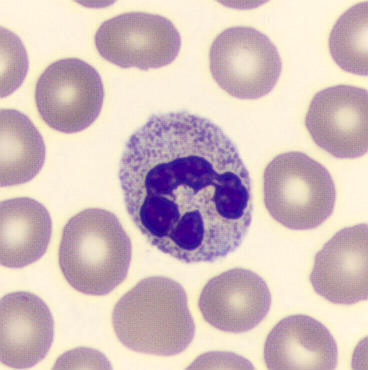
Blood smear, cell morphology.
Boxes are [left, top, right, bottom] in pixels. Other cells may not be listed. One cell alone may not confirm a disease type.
[116, 108, 257, 267]: neutrophil